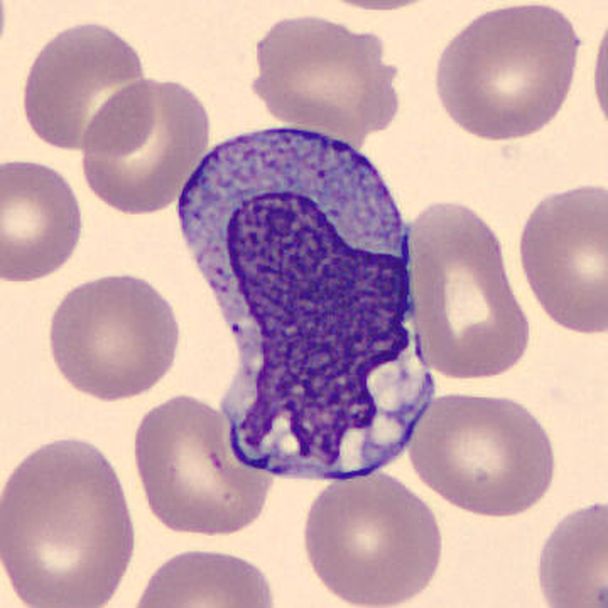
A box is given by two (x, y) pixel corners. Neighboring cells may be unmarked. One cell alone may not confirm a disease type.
Stained blood film.
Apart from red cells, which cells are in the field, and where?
Monocyte: (139, 128)-(475, 444)